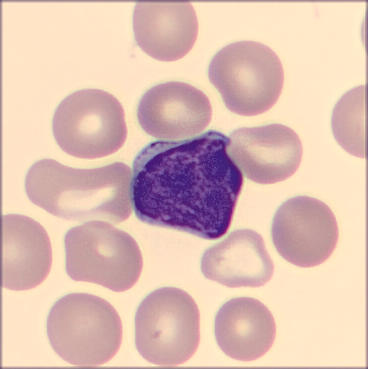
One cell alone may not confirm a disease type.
Stained blood film.
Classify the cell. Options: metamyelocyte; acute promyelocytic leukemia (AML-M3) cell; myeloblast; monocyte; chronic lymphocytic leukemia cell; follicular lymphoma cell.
The cell is a chronic lymphocytic leukemia cell.